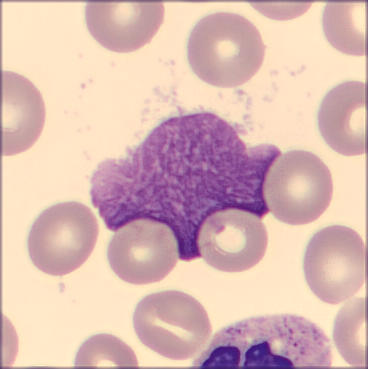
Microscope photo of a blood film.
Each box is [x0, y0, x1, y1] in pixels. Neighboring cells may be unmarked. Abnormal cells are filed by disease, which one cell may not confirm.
Lysed cell: [90, 112, 268, 261]